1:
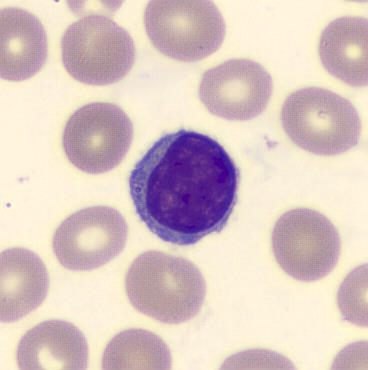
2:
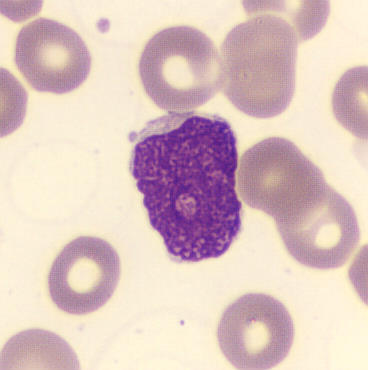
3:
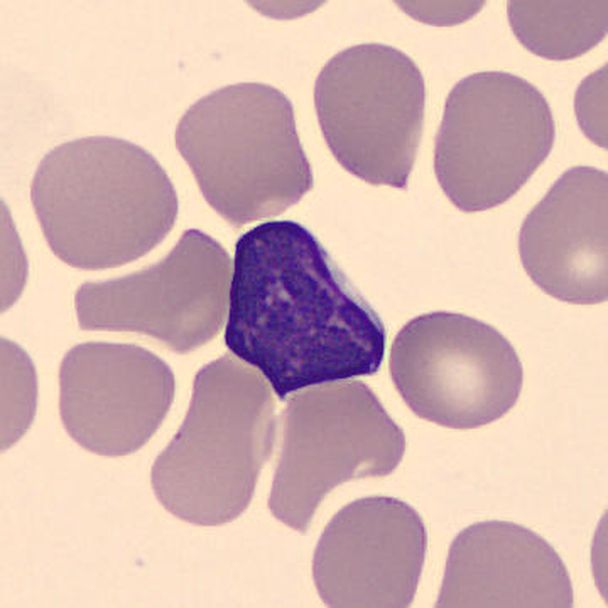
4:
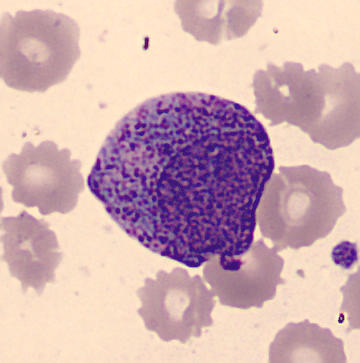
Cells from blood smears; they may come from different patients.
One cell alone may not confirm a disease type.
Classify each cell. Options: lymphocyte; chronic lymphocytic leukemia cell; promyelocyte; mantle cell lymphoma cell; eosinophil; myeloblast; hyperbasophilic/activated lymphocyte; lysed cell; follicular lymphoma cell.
1: lymphocyte
2: myeloblast
3: chronic lymphocytic leukemia cell
4: promyelocyte